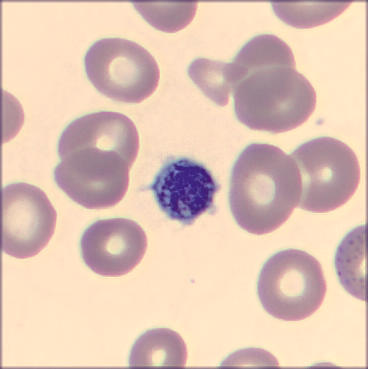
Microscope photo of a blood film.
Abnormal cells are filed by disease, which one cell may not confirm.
Cell type: giant platelet.